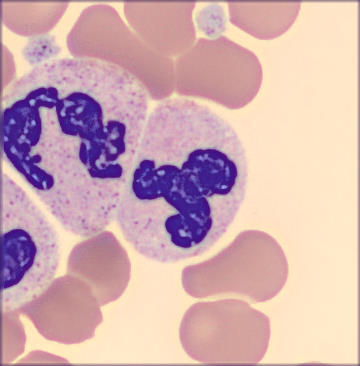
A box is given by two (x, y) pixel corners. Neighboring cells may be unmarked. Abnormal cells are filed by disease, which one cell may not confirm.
Microscope photo of a blood film.
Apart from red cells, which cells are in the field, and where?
Neutrophil: (0, 58)-(146, 238)
Neutrophil: (118, 99)-(251, 265)